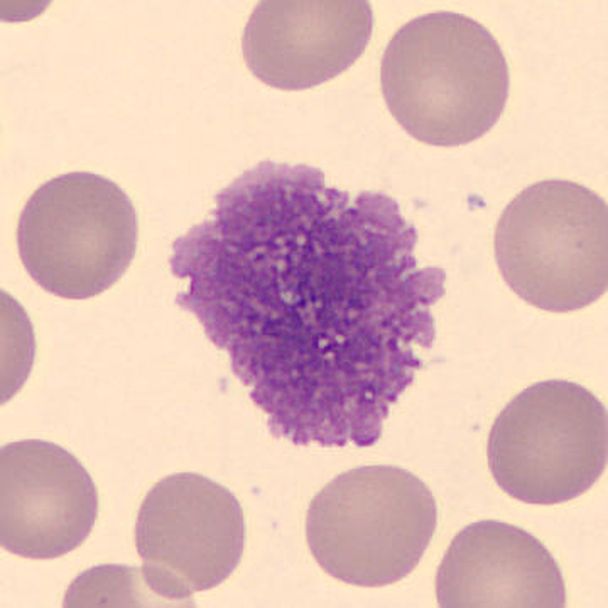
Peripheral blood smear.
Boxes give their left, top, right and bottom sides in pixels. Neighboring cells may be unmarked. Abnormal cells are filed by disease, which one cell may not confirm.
left=169, top=162, right=442, bottom=451: lysed cell